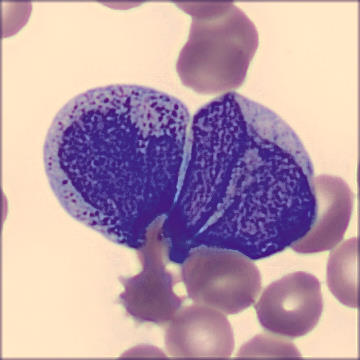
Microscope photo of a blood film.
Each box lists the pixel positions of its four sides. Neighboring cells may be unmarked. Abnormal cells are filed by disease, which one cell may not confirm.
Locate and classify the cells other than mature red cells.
Acute promyelocytic leukemia (AML-M3) cell: left=42, top=82, right=190, bottom=248
Acute promyelocytic leukemia (AML-M3) cell: left=163, top=89, right=318, bottom=264